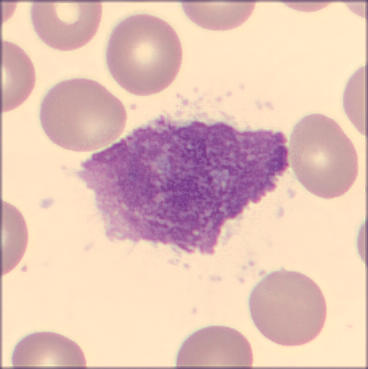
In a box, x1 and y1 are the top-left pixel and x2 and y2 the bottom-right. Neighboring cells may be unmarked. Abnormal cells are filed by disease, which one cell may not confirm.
Stained blood film.
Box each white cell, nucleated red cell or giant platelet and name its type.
Lysed cell: x1=81 y1=101 x2=287 y2=256